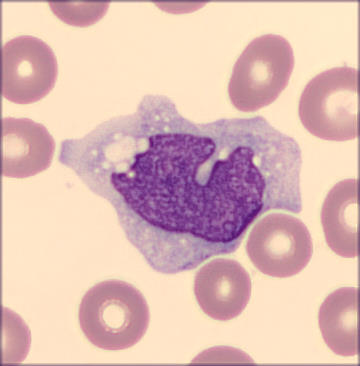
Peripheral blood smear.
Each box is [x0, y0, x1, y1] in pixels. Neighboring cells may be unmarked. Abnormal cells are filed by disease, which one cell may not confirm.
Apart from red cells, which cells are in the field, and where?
Monocyte: [65, 96, 299, 277]